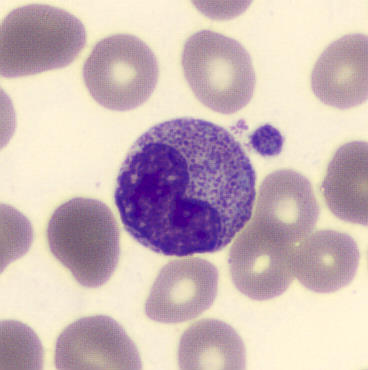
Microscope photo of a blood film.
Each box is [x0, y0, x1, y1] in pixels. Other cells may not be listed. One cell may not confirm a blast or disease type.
[112, 116, 259, 260]: metamyelocyte